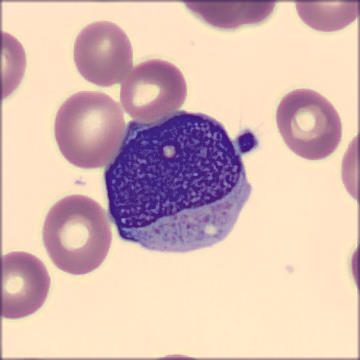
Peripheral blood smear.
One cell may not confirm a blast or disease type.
Acute promyelocytic leukemia (AML-M3) cell.